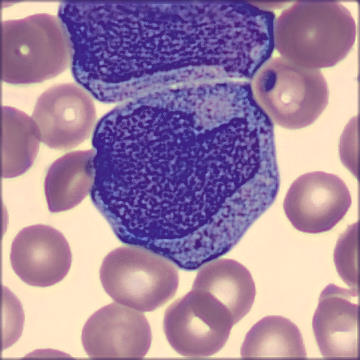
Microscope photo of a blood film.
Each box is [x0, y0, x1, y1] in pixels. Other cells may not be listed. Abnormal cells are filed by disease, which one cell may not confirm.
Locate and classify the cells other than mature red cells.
Acute promyelocytic leukemia (AML-M3) cell: [38, 0, 296, 78]
Acute promyelocytic leukemia (AML-M3) cell: [86, 64, 280, 312]